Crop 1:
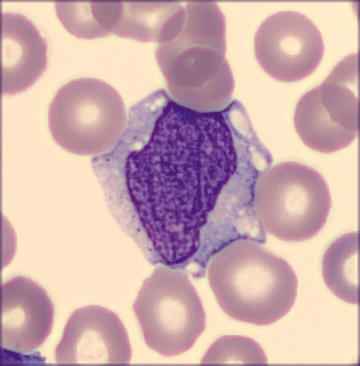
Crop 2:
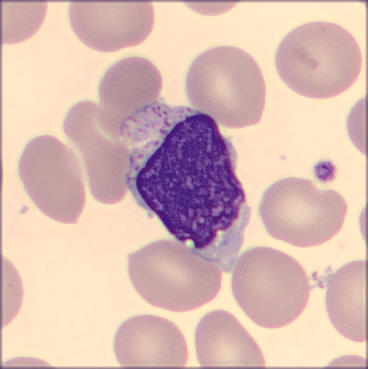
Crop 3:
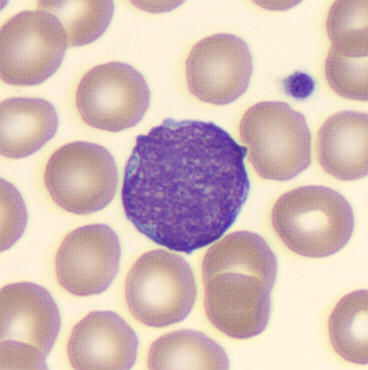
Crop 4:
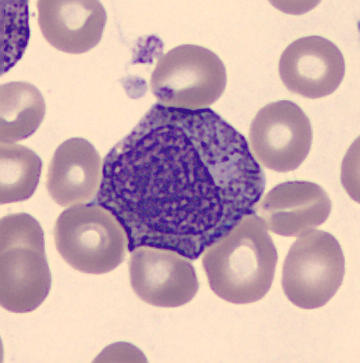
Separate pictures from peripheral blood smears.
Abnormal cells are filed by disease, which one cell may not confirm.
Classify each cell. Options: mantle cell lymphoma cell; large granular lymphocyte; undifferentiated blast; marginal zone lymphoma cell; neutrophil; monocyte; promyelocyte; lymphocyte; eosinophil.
Crop 1: monocyte
Crop 2: large granular lymphocyte
Crop 3: mantle cell lymphoma cell
Crop 4: promyelocyte